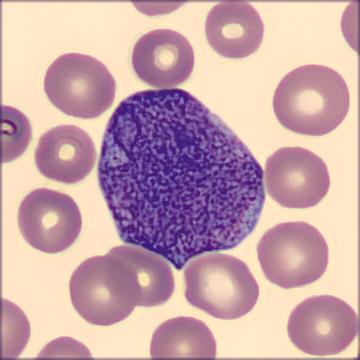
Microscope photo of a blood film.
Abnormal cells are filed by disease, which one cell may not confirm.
The cell is an acute promyelocytic leukemia (AML-M3) cell.